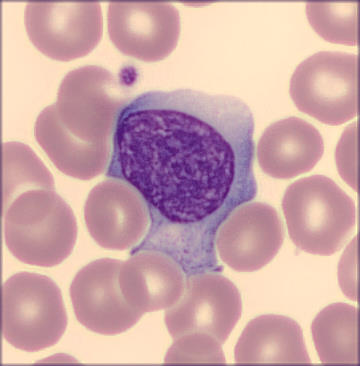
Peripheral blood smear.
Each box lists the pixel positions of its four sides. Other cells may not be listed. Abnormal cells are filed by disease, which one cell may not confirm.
left=107, top=88, right=254, bottom=268: hyperbasophilic/activated lymphocyte